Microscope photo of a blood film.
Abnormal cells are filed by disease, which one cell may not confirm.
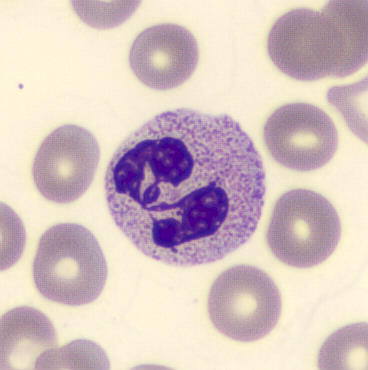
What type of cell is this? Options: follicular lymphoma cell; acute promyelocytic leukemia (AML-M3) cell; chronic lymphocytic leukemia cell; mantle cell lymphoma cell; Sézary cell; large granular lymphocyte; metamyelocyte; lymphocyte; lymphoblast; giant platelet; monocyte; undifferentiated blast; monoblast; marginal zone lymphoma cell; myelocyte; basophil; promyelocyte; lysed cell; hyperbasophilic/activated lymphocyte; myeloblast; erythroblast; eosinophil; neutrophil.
Neutrophil.